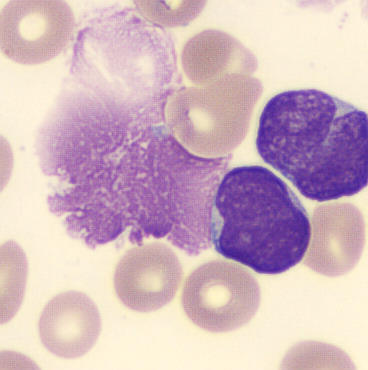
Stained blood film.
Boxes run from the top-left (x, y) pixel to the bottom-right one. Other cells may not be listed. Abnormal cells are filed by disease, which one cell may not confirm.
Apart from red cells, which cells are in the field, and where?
3 cells are marked: mantle cell lymphoma cell (2) and lysed cell (1).
Lysed cell: (11, 27) to (195, 265)
Mantle cell lymphoma cell: (208, 163) to (311, 276)
Mantle cell lymphoma cell: (254, 85) to (367, 201)